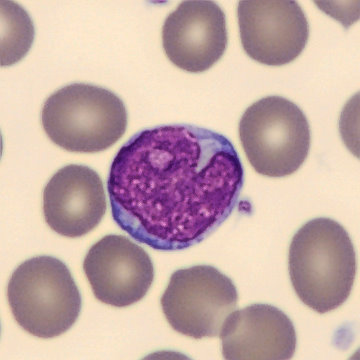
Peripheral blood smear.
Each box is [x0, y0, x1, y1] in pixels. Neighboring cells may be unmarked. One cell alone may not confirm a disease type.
Follicular lymphoma cell: [103, 120, 244, 253]